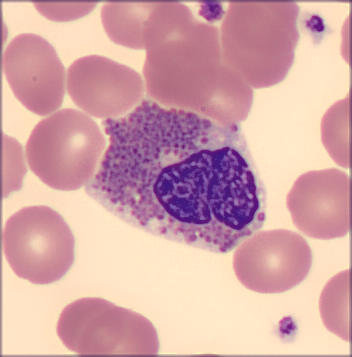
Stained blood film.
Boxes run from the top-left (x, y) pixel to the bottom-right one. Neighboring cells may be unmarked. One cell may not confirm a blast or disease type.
Eosinophil: (84, 98) to (264, 255)